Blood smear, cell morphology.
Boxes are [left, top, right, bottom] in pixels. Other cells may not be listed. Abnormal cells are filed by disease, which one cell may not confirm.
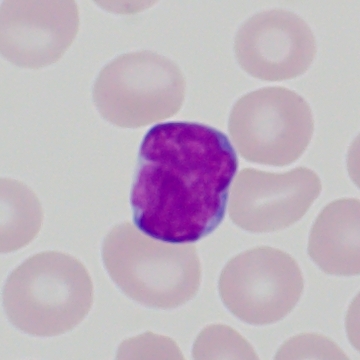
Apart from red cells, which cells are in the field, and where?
Follicular lymphoma cell: [124, 116, 240, 246]